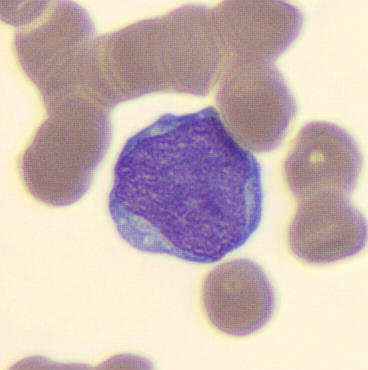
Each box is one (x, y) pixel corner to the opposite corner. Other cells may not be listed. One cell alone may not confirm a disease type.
Peripheral blood smear.
Undifferentiated blast: (102, 105) to (272, 270)